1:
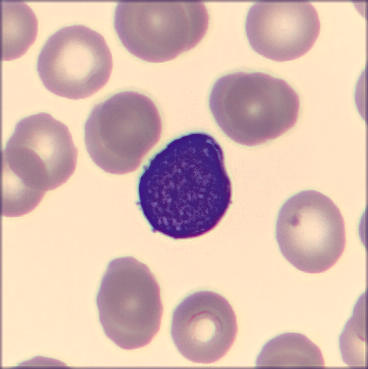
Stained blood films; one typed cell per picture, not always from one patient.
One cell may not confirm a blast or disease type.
Lymphoblast.
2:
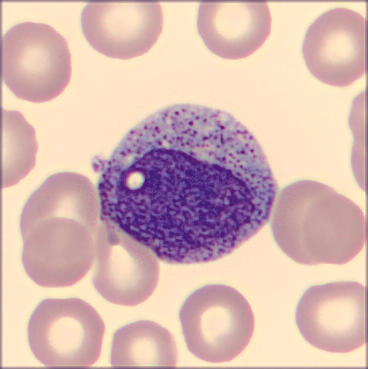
Myelocyte.